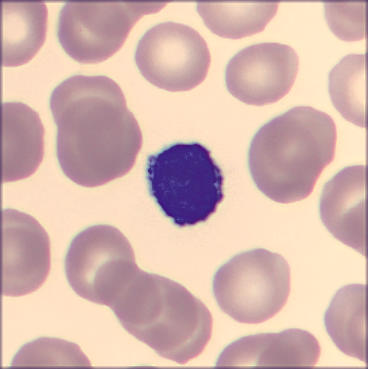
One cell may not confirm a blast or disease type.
Stained blood film.
Cell type: lymphocyte.